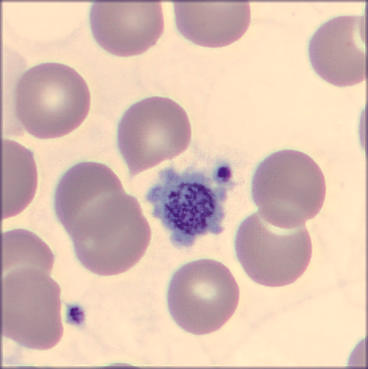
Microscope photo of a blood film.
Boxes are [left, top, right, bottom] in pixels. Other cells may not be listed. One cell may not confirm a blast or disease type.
[143, 163, 233, 247]: giant platelet